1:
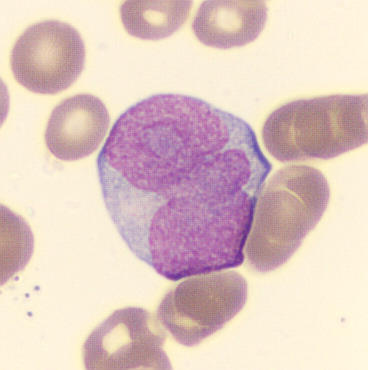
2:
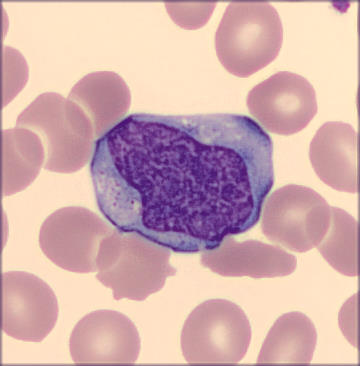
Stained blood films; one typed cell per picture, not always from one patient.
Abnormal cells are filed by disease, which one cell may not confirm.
1: acute promyelocytic leukemia (AML-M3) cell
2: hyperbasophilic/activated lymphocyte